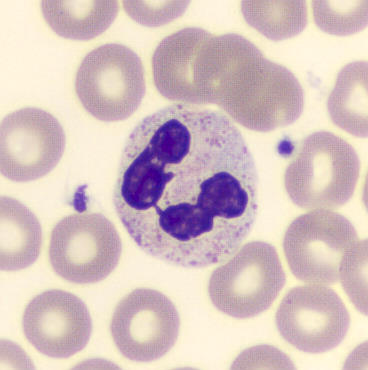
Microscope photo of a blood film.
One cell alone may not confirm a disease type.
Neutrophil.